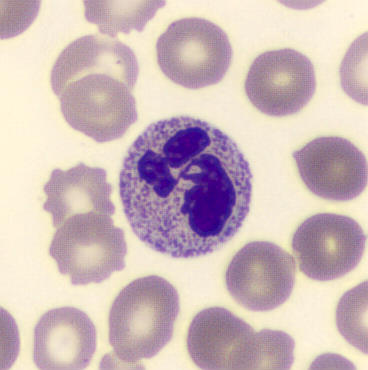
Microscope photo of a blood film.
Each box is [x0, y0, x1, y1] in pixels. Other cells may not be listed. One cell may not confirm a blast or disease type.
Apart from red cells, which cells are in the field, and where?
Neutrophil: [115, 113, 258, 262]